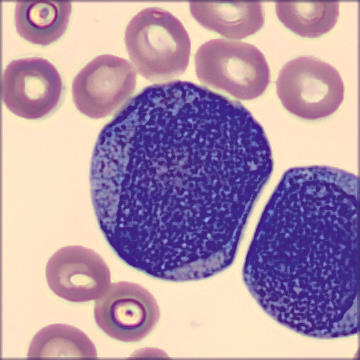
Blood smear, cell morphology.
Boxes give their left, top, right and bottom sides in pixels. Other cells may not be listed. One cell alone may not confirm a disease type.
Acute promyelocytic leukemia (AML-M3) cell: left=86, top=78, right=269, bottom=285
Acute promyelocytic leukemia (AML-M3) cell: left=255, top=142, right=354, bottom=339